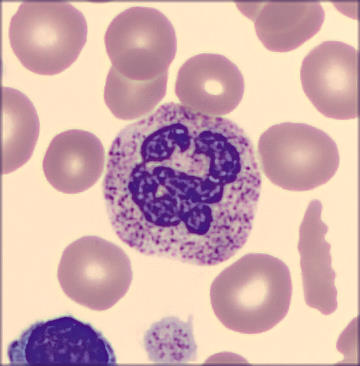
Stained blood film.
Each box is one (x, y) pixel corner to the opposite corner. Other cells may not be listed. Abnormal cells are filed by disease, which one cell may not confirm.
Neutrophil: (101, 102) to (261, 268)